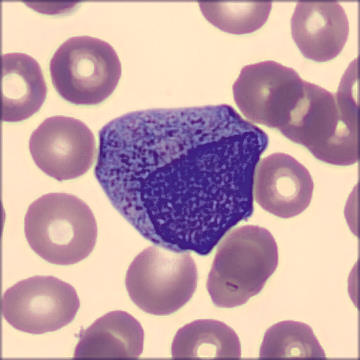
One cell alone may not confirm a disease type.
Peripheral blood smear.
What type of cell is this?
Acute promyelocytic leukemia (AML-M3) cell.